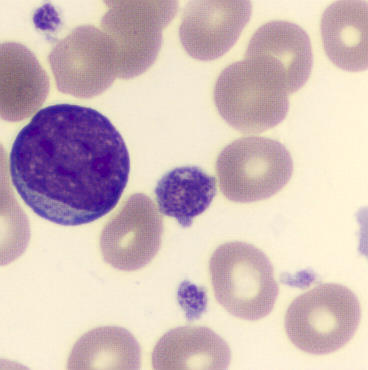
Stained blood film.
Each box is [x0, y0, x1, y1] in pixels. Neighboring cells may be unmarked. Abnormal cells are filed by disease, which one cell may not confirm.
Giant platelet: [138, 150, 262, 274]